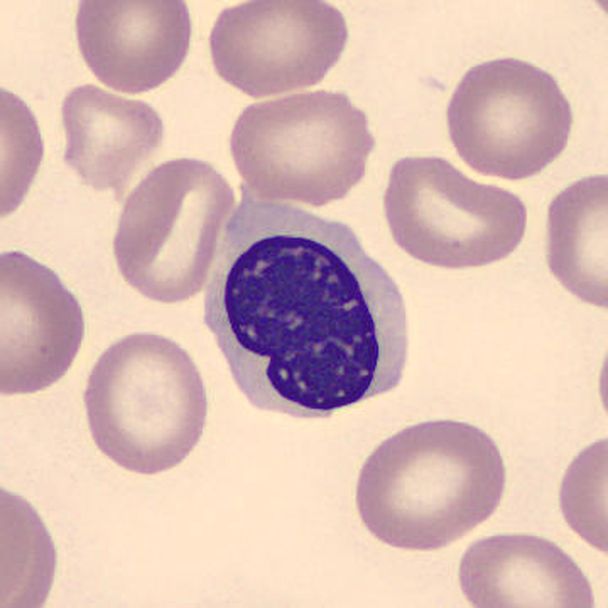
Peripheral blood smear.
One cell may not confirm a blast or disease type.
This is an erythroblast.